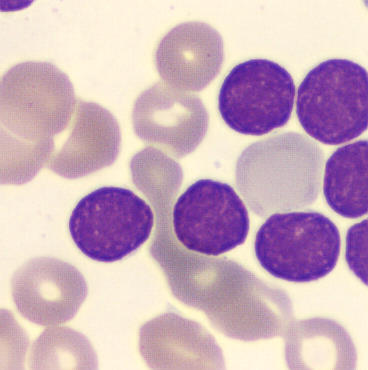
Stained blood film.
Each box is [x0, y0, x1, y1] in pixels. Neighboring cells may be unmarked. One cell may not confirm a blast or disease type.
Follicular lymphoma cell: [67, 184, 153, 262]
Follicular lymphoma cell: [167, 177, 252, 256]
Follicular lymphoma cell: [217, 56, 296, 137]
Follicular lymphoma cell: [252, 209, 343, 283]
Follicular lymphoma cell: [294, 51, 355, 147]
5 cells are marked: follicular lymphoma cell (5).